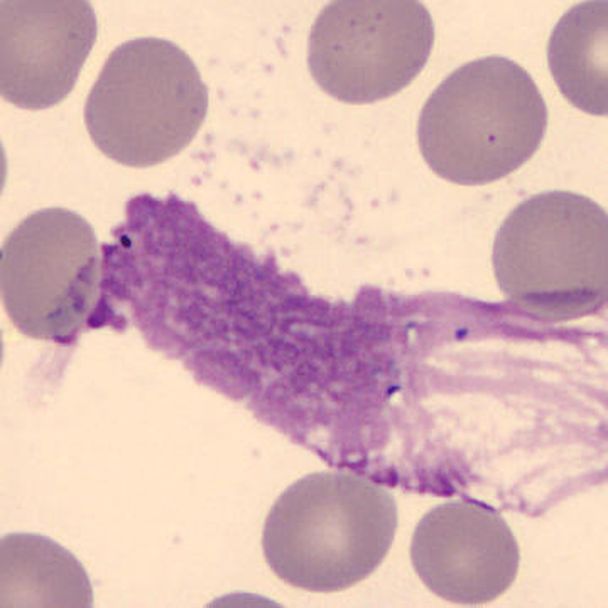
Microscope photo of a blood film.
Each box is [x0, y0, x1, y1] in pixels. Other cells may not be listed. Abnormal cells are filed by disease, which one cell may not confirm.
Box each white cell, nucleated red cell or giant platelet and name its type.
Lysed cell: [85, 191, 567, 435]